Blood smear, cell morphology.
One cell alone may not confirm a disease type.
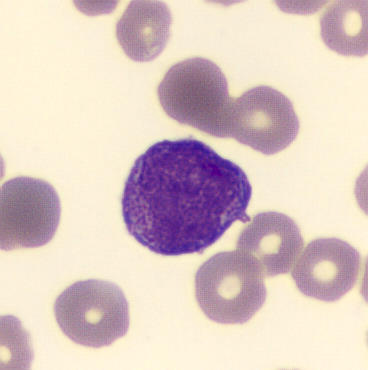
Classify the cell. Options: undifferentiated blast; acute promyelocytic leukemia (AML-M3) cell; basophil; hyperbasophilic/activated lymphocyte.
The cell is an acute promyelocytic leukemia (AML-M3) cell.